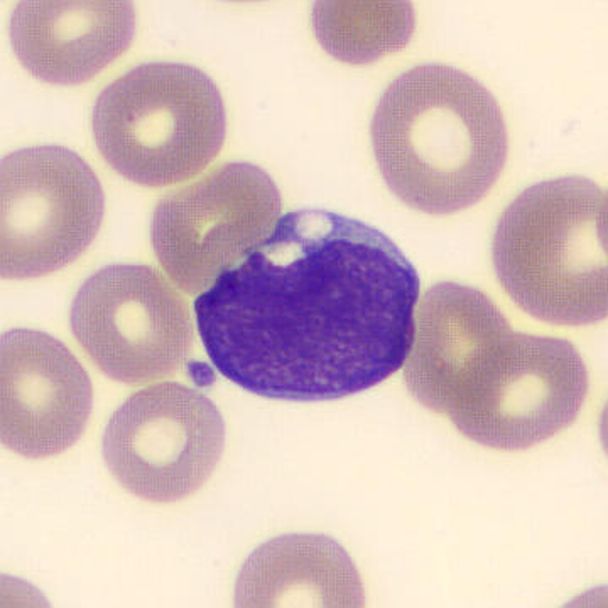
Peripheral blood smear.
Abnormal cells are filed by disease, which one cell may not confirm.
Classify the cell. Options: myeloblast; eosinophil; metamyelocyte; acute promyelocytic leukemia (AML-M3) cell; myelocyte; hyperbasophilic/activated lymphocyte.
This is a myeloblast.